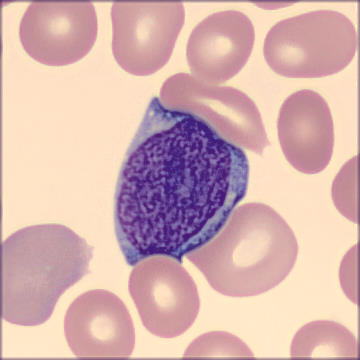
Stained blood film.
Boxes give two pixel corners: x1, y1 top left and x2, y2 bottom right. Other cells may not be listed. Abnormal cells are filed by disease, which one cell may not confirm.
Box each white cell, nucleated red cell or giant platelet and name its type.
Undifferentiated blast: x1=112 y1=88 x2=250 y2=275